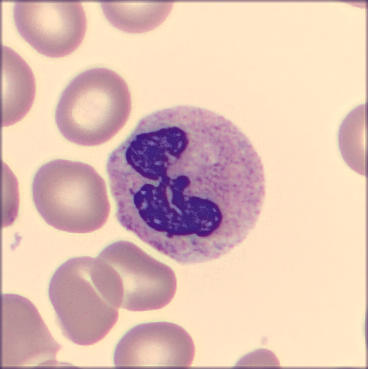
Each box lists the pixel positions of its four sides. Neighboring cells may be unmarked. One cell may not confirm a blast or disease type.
Blood smear, cell morphology.
Neutrophil: left=106, top=105, right=266, bottom=266